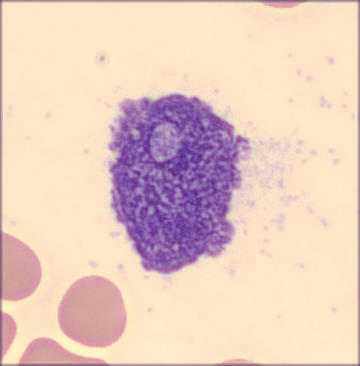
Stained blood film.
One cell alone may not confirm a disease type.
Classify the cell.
The cell is a lysed cell.